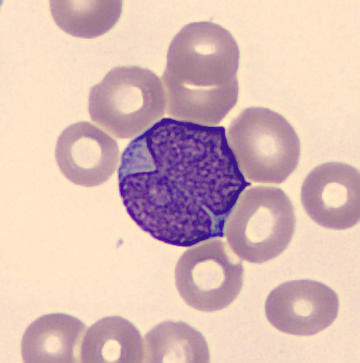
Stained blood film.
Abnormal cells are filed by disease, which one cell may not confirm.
Myeloblast.